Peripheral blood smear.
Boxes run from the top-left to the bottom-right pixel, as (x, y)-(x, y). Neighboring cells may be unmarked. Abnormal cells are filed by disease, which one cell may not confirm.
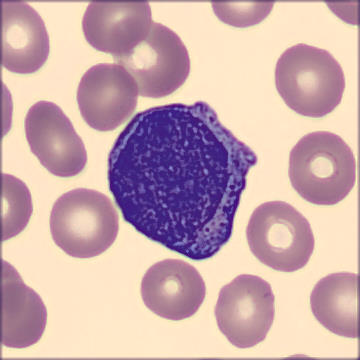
(105, 101)-(256, 260): acute promyelocytic leukemia (AML-M3) cell